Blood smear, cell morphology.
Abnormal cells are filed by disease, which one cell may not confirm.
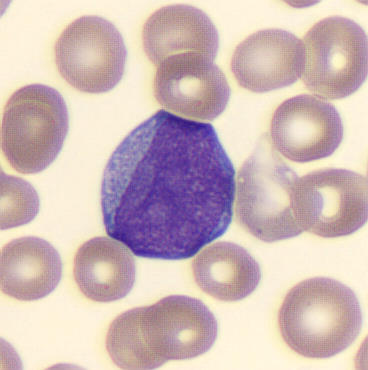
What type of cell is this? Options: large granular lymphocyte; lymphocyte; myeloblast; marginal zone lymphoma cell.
The cell is a myeloblast.